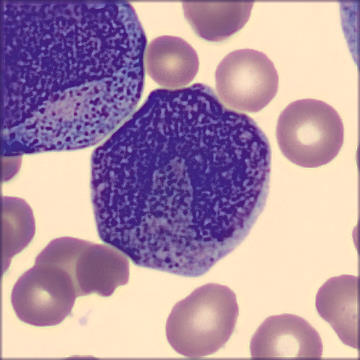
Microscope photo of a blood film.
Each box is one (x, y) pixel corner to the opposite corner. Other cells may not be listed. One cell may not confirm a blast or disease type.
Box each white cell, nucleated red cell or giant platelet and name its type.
Acute promyelocytic leukemia (AML-M3) cell: (1, 1) to (148, 152)
Acute promyelocytic leukemia (AML-M3) cell: (87, 80) to (273, 278)